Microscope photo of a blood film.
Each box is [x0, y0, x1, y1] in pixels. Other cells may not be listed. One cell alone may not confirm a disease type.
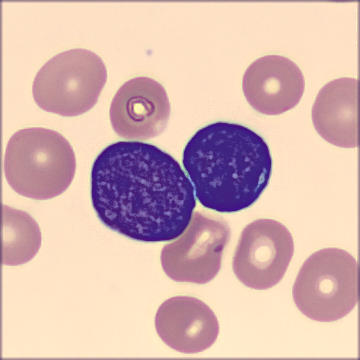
[89, 138, 197, 244]: lymphoblast
[181, 118, 274, 214]: lymphoblast